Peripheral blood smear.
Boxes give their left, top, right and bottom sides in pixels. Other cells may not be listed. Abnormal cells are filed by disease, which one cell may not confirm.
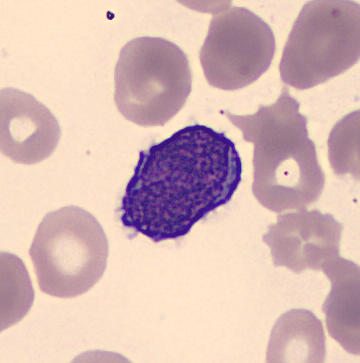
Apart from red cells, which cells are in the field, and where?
Acute promyelocytic leukemia (AML-M3) cell: left=116, top=123, right=244, bottom=244